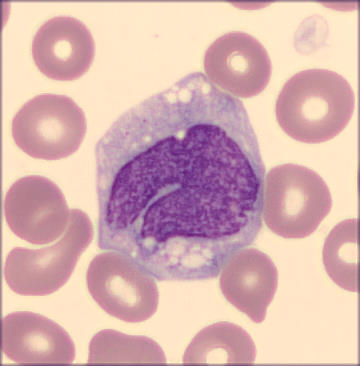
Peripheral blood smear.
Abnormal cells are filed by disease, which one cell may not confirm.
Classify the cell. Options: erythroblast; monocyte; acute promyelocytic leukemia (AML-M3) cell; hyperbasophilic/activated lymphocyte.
The cell is a monocyte.